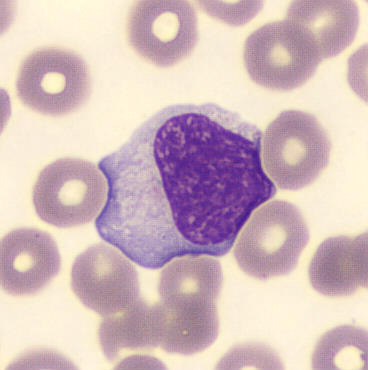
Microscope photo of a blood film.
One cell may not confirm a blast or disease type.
Classified as a hyperbasophilic/activated lymphocyte.